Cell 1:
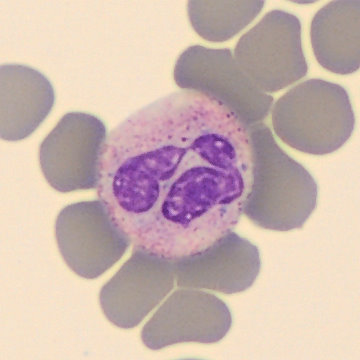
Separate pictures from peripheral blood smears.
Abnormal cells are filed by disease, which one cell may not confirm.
Neutrophil.
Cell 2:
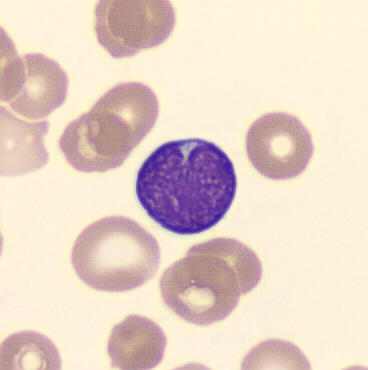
Lymphoblast.
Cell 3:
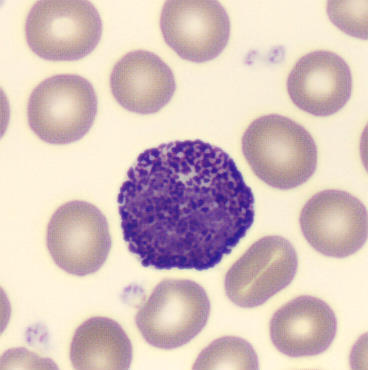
Basophil.
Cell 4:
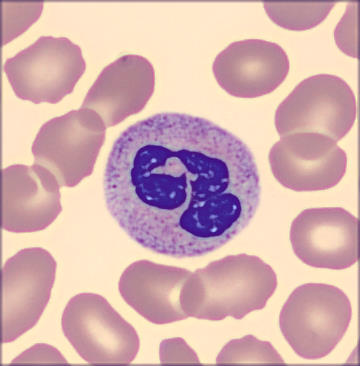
Neutrophil.